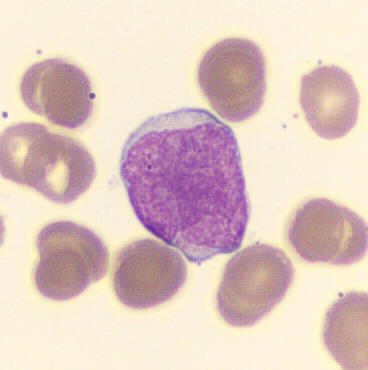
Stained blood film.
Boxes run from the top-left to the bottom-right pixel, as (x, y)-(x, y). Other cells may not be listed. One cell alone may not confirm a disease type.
(118, 105)-(255, 264): acute promyelocytic leukemia (AML-M3) cell